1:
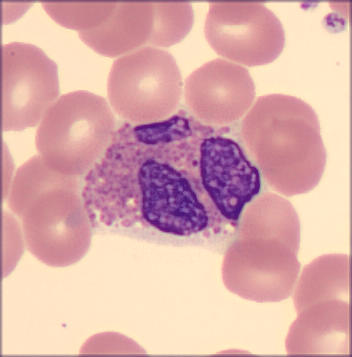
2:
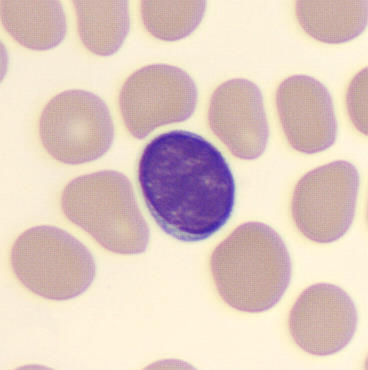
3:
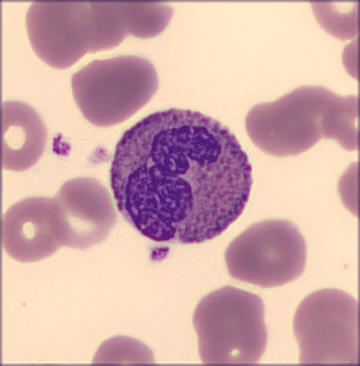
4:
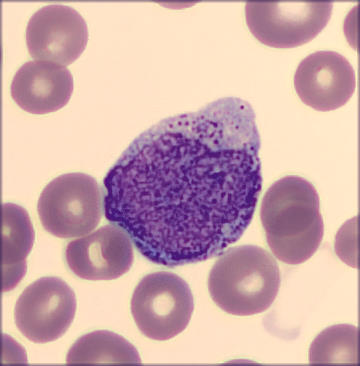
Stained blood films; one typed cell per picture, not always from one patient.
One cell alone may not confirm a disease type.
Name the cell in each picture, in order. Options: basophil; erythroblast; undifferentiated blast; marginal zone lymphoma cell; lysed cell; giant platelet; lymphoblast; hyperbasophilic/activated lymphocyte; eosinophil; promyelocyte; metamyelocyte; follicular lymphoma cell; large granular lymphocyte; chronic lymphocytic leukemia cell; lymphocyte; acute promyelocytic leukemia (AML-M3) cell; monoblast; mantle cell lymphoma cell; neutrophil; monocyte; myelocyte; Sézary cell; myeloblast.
1: eosinophil
2: chronic lymphocytic leukemia cell
3: eosinophil
4: myeloblast